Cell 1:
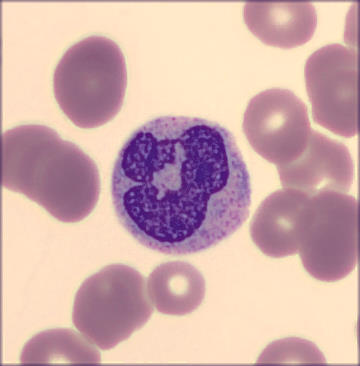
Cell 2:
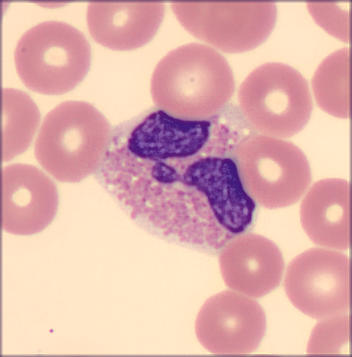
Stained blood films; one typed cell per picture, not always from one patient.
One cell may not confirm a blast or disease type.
Cell 1: monocyte
Cell 2: eosinophil